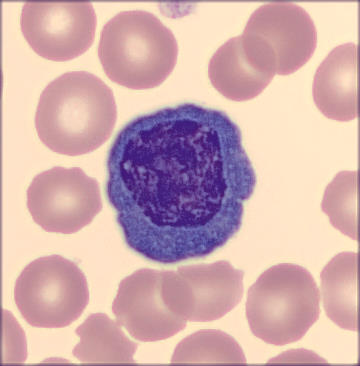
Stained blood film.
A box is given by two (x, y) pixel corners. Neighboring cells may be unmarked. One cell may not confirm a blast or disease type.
Hyperbasophilic/activated lymphocyte: (101, 101)-(255, 265)